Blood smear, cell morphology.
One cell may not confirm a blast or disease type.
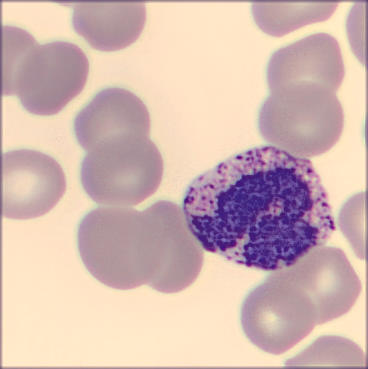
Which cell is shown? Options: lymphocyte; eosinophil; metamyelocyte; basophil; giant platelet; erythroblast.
Basophil.